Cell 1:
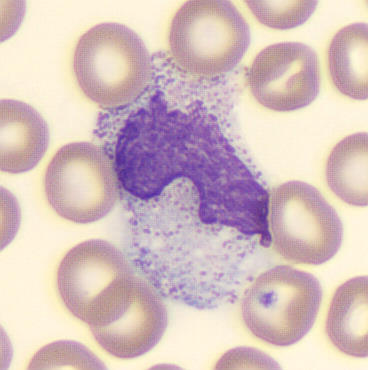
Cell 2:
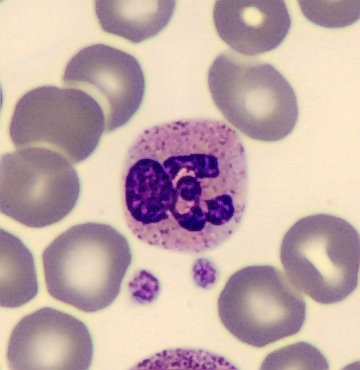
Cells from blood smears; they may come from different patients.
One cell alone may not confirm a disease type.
Cell 1: metamyelocyte
Cell 2: neutrophil